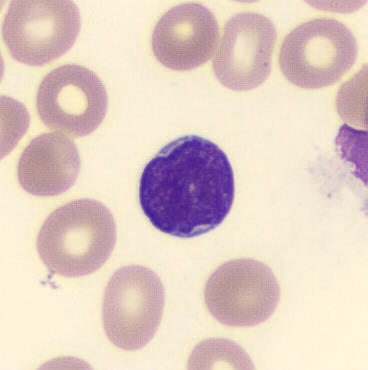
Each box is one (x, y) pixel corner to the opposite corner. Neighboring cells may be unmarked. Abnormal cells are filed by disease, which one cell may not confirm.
Stained blood film.
(135, 131) to (239, 241): lymphocyte